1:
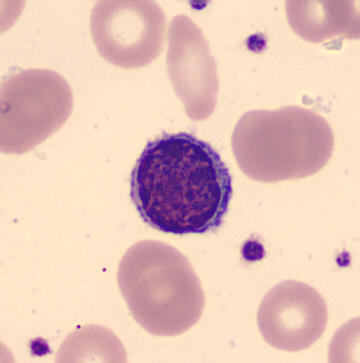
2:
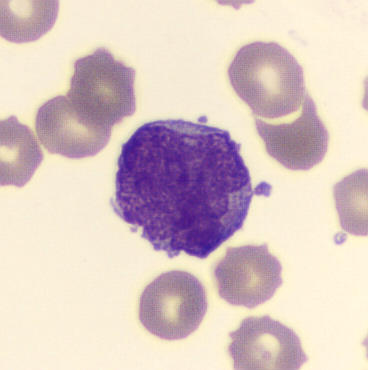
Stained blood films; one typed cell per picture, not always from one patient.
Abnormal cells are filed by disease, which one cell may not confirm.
1: marginal zone lymphoma cell
2: acute promyelocytic leukemia (AML-M3) cell